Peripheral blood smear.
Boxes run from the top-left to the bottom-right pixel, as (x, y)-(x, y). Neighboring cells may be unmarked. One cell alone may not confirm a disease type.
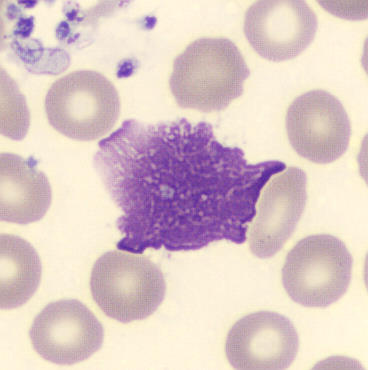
Lysed cell: (92, 114)-(263, 258)